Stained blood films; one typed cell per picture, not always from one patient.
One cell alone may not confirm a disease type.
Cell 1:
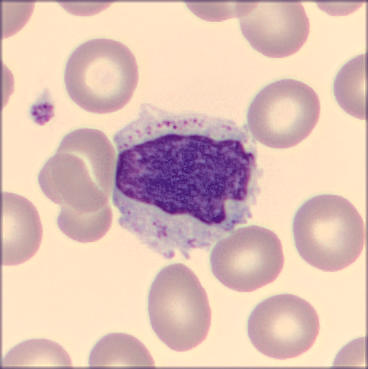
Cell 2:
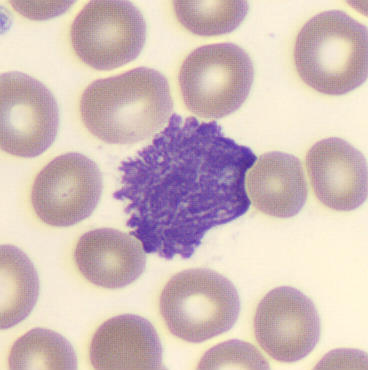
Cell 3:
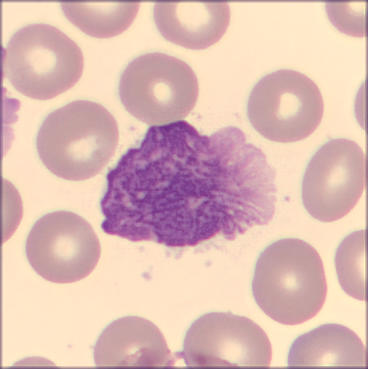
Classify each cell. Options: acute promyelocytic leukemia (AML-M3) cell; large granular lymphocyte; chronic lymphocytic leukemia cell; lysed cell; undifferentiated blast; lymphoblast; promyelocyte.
Cell 1: large granular lymphocyte
Cell 2: lysed cell
Cell 3: lysed cell